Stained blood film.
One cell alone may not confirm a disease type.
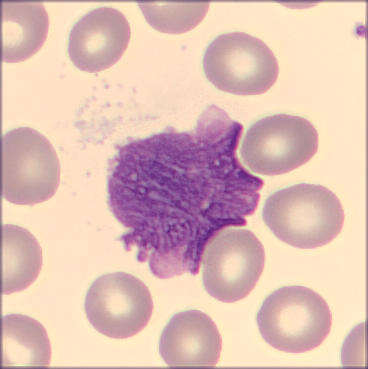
Cell type: lysed cell.